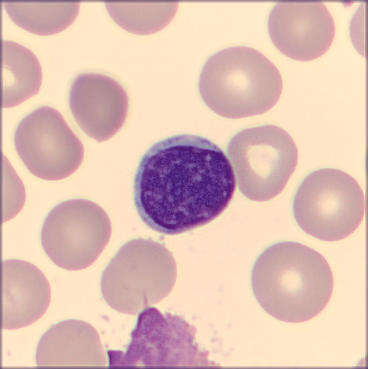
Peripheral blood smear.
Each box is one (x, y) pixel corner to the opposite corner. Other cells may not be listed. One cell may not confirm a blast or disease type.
Lysed cell: (74, 297) to (231, 365)
Chronic lymphocytic leukemia cell: (132, 132) to (234, 235)